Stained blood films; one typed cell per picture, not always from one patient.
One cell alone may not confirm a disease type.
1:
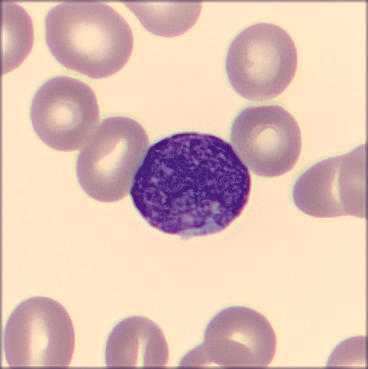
Lymphoblast.
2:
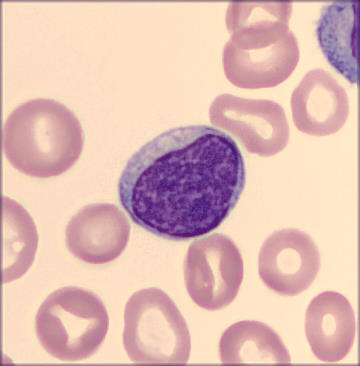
Chronic lymphocytic leukemia cell.